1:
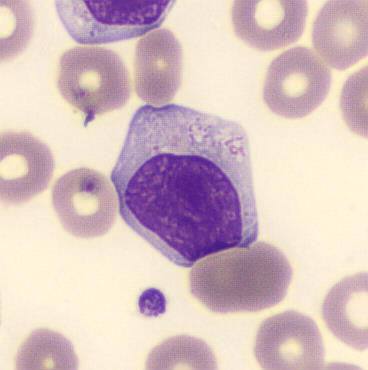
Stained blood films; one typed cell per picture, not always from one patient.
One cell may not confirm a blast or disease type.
Large granular lymphocyte.
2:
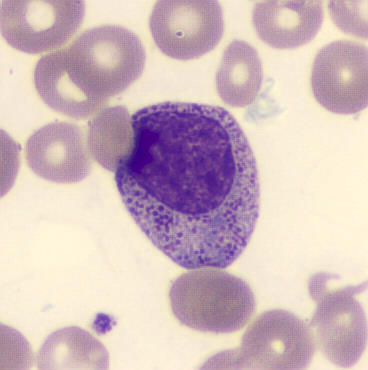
Myelocyte.